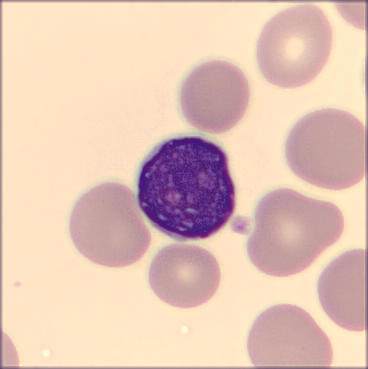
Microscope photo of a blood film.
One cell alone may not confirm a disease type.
Lymphoblast.